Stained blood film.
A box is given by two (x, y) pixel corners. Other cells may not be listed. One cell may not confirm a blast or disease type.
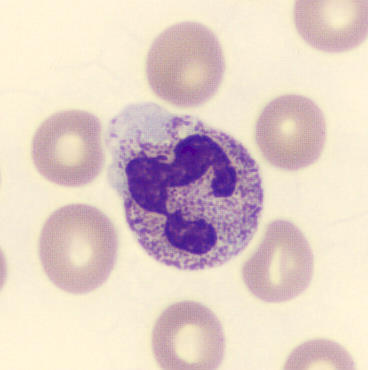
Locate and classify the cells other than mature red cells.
Neutrophil: (105, 105)-(266, 273)